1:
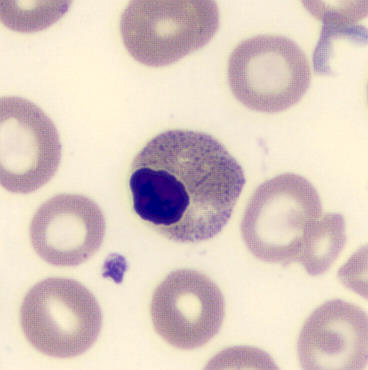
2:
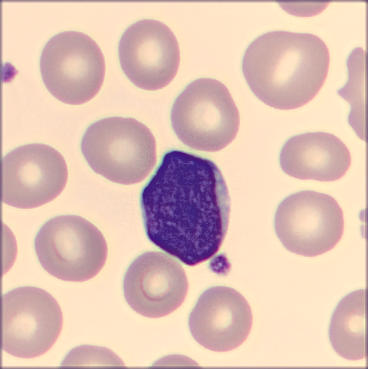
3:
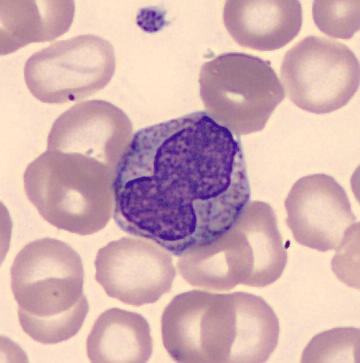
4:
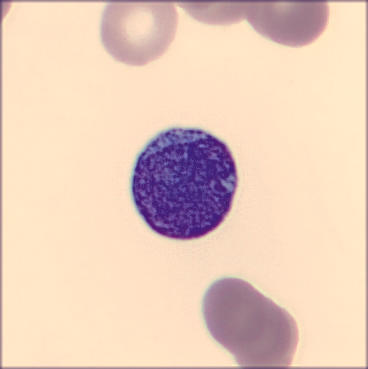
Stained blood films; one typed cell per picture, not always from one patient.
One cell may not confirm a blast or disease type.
1: erythroblast
2: chronic lymphocytic leukemia cell
3: metamyelocyte
4: myeloblast